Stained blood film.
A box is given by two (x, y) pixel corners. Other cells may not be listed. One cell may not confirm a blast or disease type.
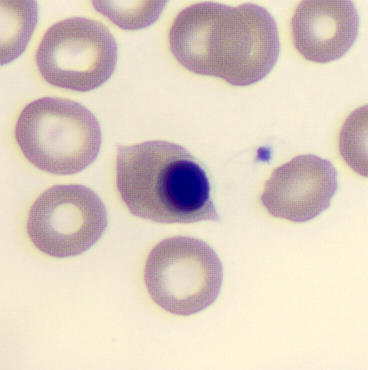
Erythroblast: (113, 136)-(221, 227)